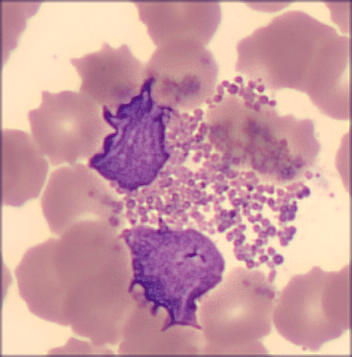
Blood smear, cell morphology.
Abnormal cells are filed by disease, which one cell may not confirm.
The cell is an eosinophil.